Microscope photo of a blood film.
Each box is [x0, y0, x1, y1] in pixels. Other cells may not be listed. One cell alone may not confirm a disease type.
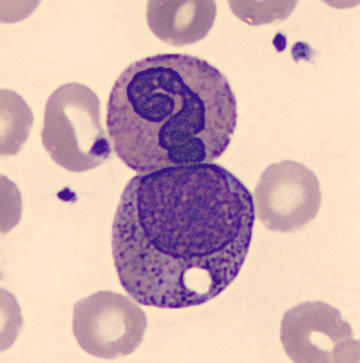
[109, 162, 256, 311]: myelocyte